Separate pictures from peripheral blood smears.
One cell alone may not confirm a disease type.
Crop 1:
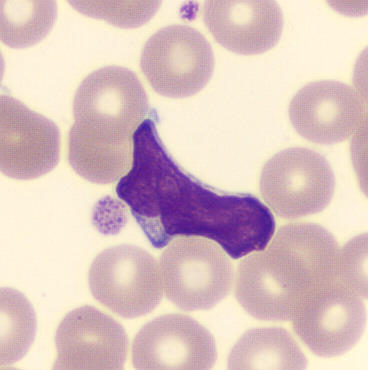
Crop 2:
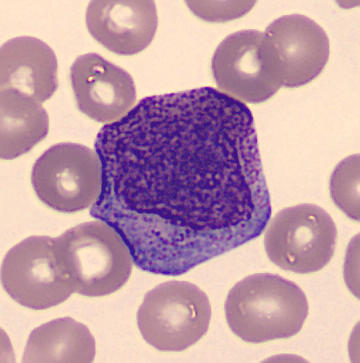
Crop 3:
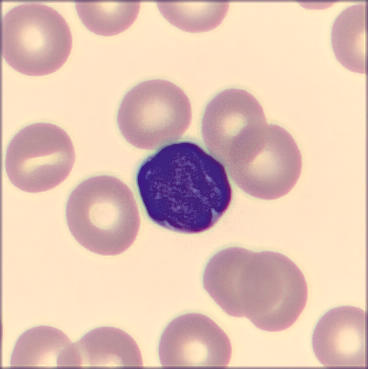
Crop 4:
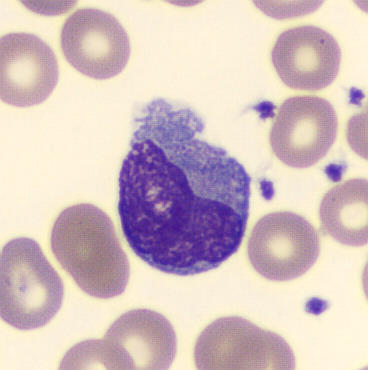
Crop 1: follicular lymphoma cell
Crop 2: promyelocyte
Crop 3: chronic lymphocytic leukemia cell
Crop 4: monocyte